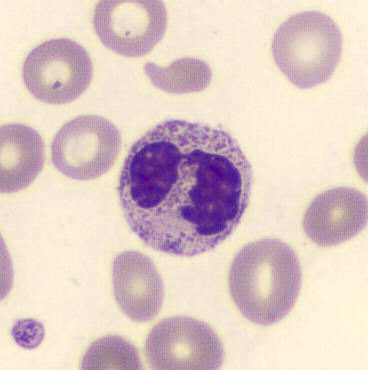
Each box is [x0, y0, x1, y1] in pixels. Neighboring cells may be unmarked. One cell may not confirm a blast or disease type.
Microscope photo of a blood film.
Neutrophil: [114, 117, 256, 261]